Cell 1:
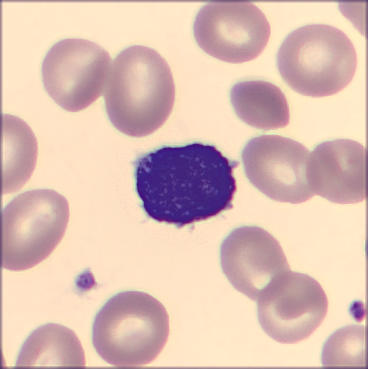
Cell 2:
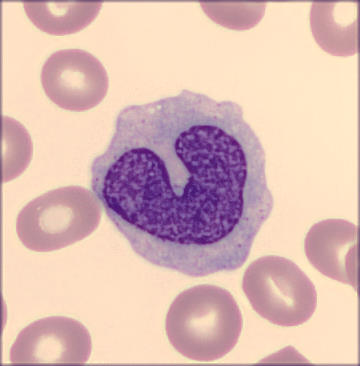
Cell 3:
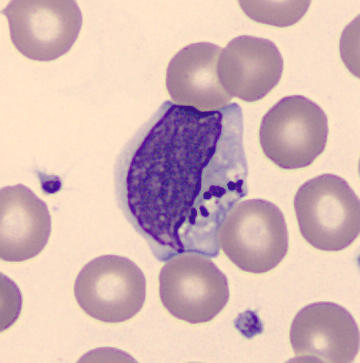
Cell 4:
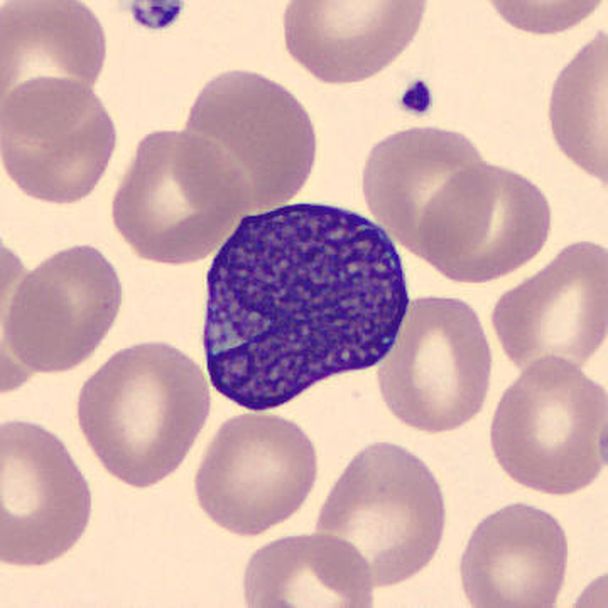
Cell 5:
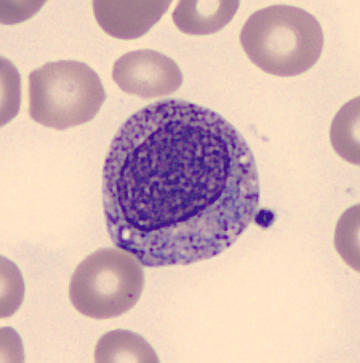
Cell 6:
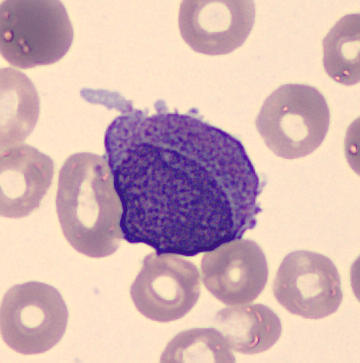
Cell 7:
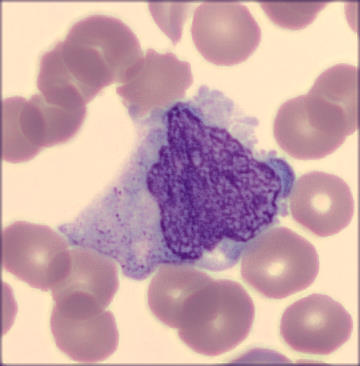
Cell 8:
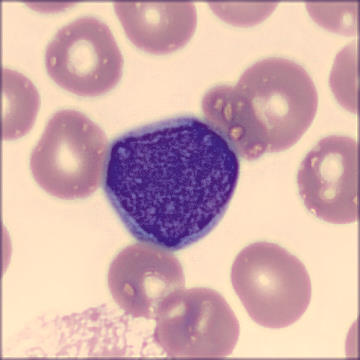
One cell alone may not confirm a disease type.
Separate pictures from peripheral blood smears.
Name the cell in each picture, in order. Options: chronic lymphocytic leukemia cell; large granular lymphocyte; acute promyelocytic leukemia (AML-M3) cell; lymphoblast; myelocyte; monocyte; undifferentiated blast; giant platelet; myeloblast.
Cell 1: lymphoblast
Cell 2: monocyte
Cell 3: large granular lymphocyte
Cell 4: undifferentiated blast
Cell 5: myelocyte
Cell 6: acute promyelocytic leukemia (AML-M3) cell
Cell 7: monocyte
Cell 8: undifferentiated blast